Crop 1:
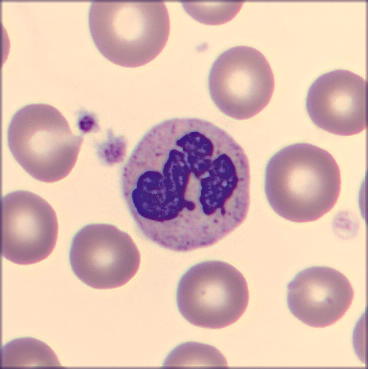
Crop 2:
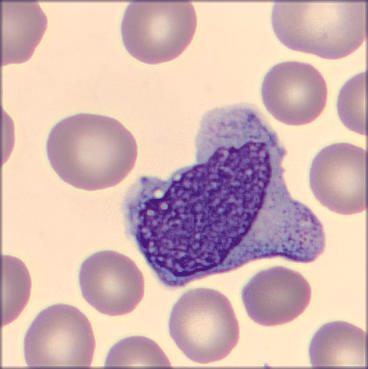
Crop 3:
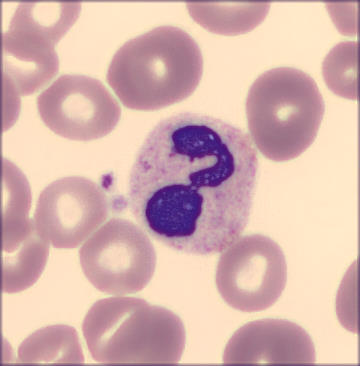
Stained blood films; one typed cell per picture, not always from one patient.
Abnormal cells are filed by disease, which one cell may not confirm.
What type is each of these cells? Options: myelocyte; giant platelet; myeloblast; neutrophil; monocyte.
Crop 1: neutrophil
Crop 2: monocyte
Crop 3: neutrophil